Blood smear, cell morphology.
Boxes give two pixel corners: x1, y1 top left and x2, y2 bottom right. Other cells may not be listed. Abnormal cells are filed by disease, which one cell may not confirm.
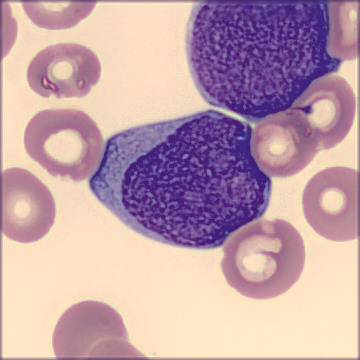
Undifferentiated blast: x1=88 y1=106 x2=275 y2=251